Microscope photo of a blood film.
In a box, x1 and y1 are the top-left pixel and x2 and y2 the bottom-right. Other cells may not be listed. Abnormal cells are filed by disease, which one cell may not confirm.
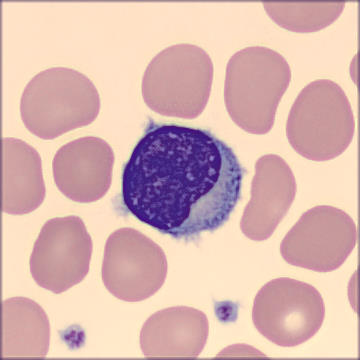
Large granular lymphocyte: x1=119 y1=121 x2=243 y2=242